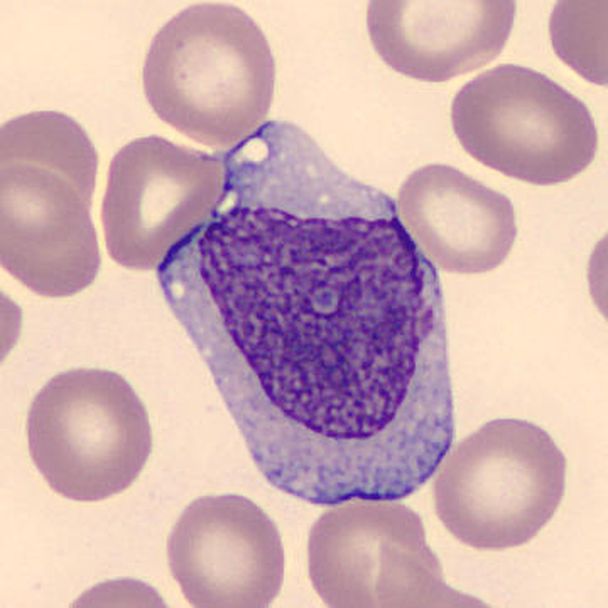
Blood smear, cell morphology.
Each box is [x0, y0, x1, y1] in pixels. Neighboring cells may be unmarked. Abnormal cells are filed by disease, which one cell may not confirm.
Myeloblast: [158, 116, 446, 509]